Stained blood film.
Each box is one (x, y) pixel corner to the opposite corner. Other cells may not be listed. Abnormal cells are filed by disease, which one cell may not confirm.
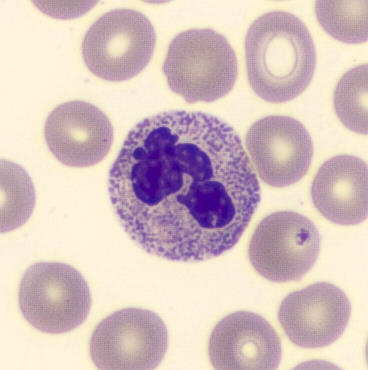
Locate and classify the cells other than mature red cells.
Neutrophil: (103, 106) to (260, 266)